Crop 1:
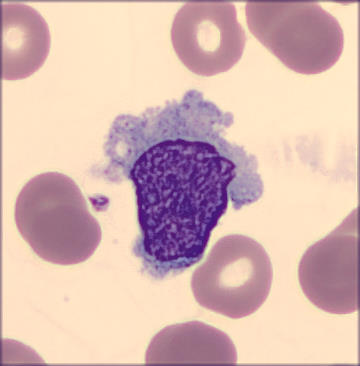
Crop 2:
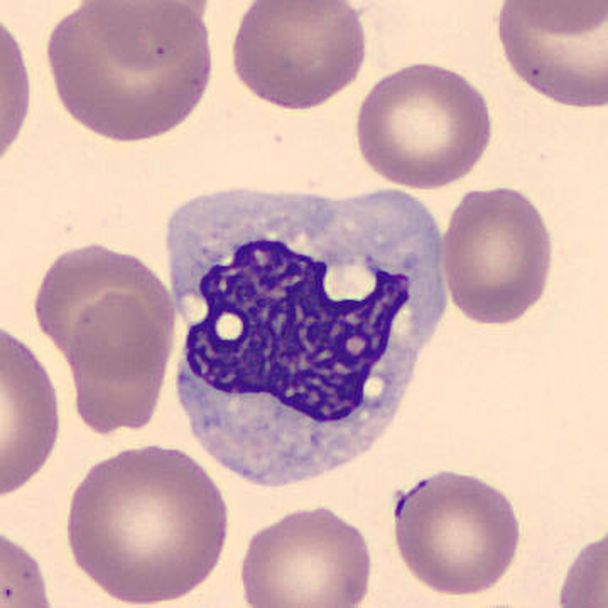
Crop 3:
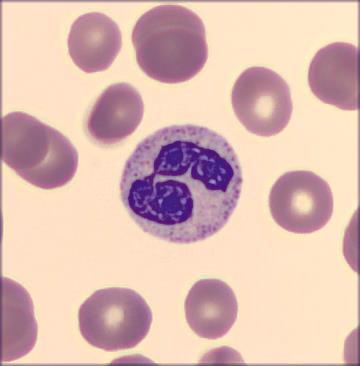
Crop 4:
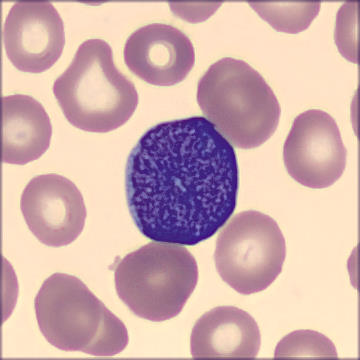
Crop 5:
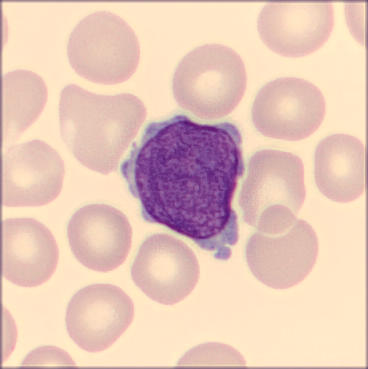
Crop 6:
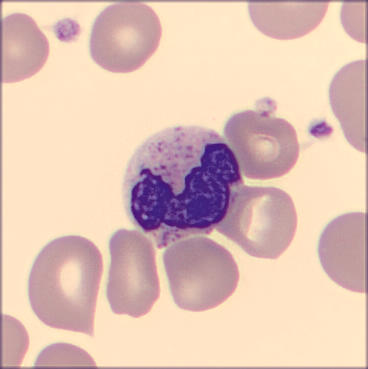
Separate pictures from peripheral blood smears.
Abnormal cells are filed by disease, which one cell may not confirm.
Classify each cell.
Crop 1: monocyte
Crop 2: monocyte
Crop 3: neutrophil
Crop 4: undifferentiated blast
Crop 5: Sézary cell
Crop 6: neutrophil